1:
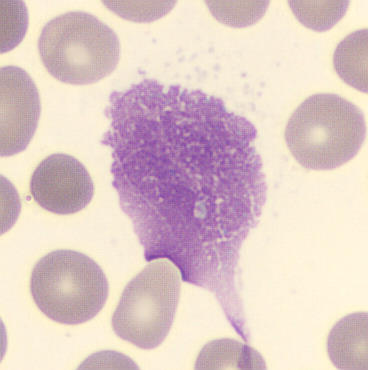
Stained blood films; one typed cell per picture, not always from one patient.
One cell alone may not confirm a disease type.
Lysed cell.
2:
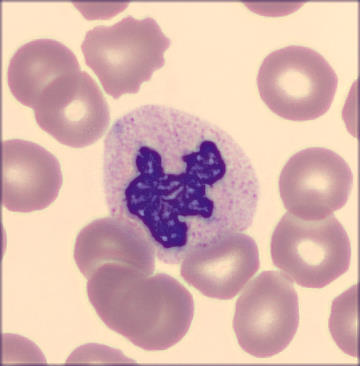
Neutrophil.
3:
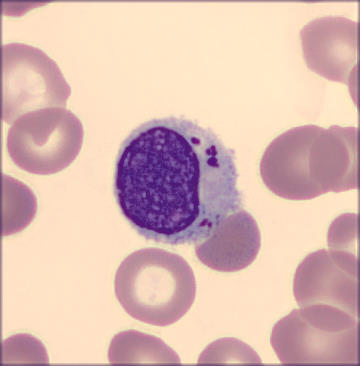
Large granular lymphocyte.
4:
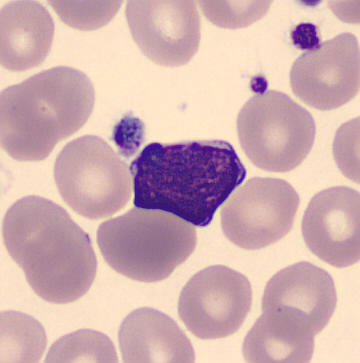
Chronic lymphocytic leukemia cell.